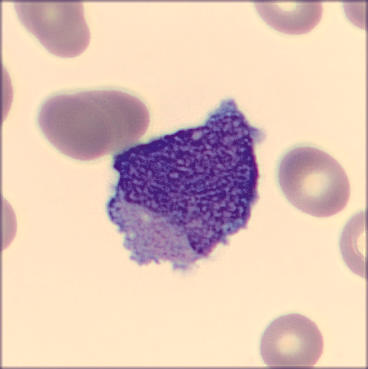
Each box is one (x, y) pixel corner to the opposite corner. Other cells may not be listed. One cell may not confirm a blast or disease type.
Blood smear, cell morphology.
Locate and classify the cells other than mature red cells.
Acute promyelocytic leukemia (AML-M3) cell: (103, 102) to (261, 273)